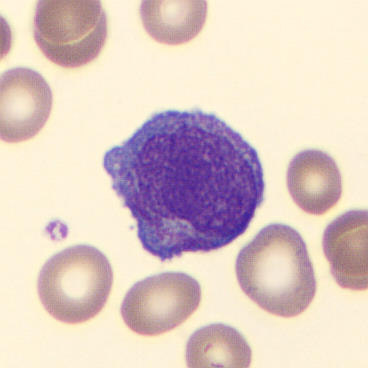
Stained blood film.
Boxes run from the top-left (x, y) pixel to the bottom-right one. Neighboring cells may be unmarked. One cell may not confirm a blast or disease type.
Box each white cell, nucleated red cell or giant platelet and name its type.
Acute promyelocytic leukemia (AML-M3) cell: (102, 103) to (270, 260)